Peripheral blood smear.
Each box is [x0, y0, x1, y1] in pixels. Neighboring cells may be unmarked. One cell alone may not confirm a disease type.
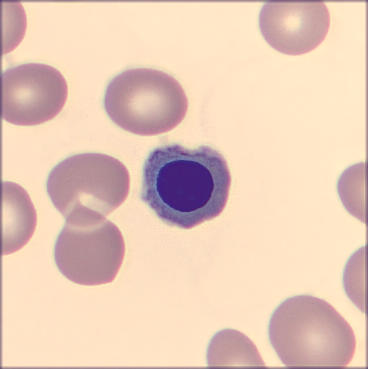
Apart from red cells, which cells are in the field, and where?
Erythroblast: [139, 141, 233, 228]